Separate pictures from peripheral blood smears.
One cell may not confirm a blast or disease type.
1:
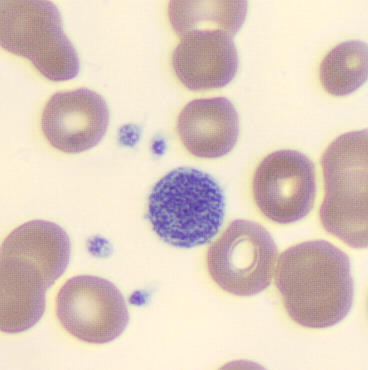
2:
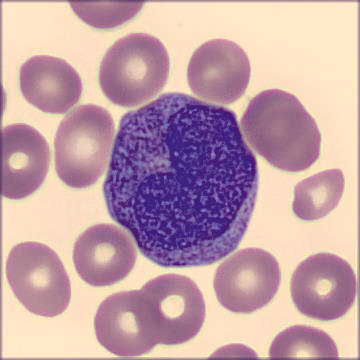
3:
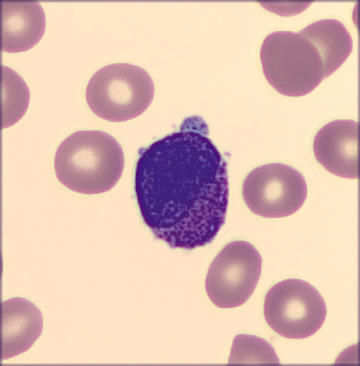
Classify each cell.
1: giant platelet
2: acute promyelocytic leukemia (AML-M3) cell
3: myeloblast